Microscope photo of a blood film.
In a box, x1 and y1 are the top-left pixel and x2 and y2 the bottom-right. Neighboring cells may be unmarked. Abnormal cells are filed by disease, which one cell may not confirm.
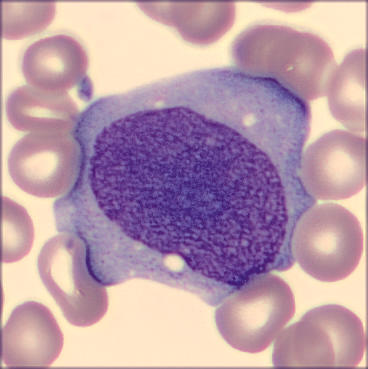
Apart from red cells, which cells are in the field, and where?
Monoblast: x1=63 y1=64 x2=314 y2=304